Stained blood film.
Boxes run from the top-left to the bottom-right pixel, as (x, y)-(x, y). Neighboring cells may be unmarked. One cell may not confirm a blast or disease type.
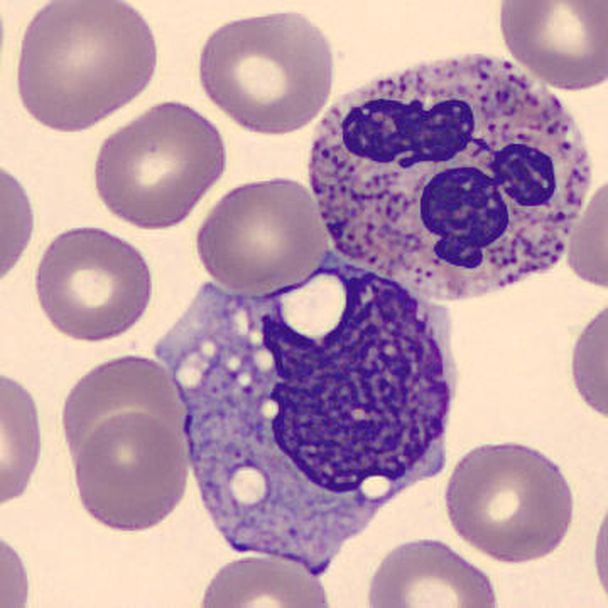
(158, 258)-(453, 572): monocyte
(309, 50)-(588, 308): neutrophil